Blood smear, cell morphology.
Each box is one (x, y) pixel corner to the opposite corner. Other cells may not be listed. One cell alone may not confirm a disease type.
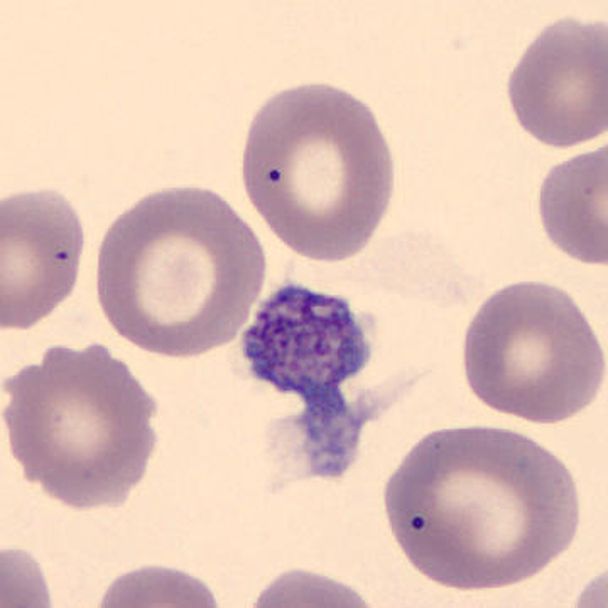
Giant platelet: (208, 269) to (372, 437)